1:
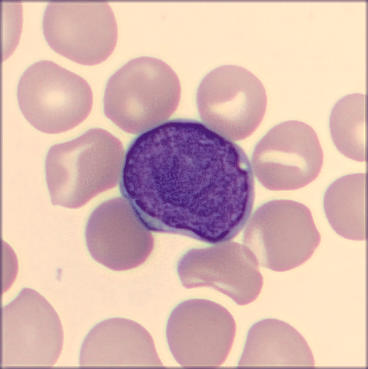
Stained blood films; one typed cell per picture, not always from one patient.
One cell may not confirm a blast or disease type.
Sézary cell.
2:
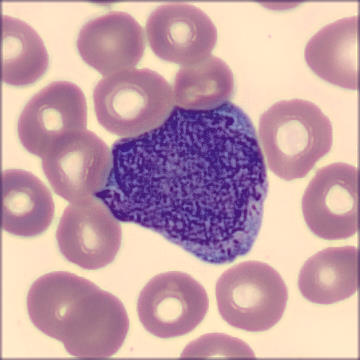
Acute promyelocytic leukemia (AML-M3) cell.
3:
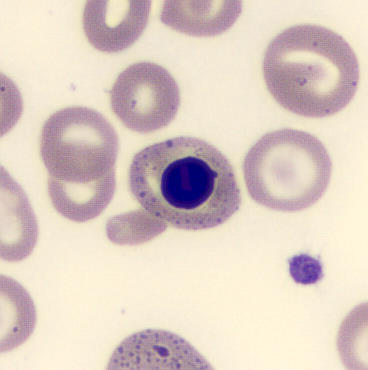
Erythroblast.
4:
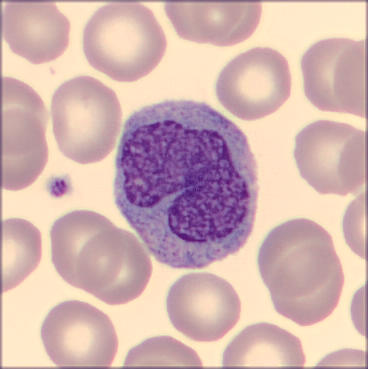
Monocyte.